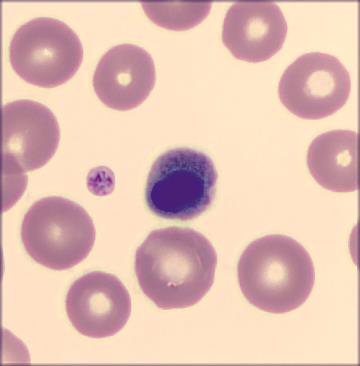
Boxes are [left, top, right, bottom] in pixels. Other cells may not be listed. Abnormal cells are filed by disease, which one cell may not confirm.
Peripheral blood smear.
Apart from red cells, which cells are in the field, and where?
Erythroblast: [143, 147, 220, 221]